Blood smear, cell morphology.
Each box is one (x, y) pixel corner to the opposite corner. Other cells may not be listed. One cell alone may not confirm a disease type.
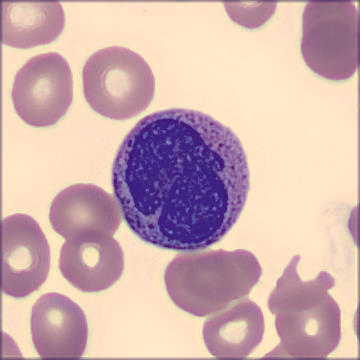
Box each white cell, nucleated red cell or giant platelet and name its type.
Acute promyelocytic leukemia (AML-M3) cell: (111, 105) to (251, 252)